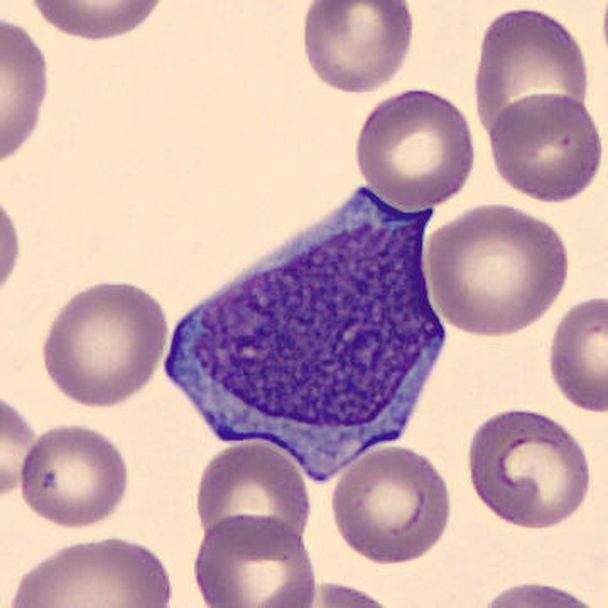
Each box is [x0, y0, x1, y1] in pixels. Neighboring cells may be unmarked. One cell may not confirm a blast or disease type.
Peripheral blood smear.
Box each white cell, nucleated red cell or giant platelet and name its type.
Myeloblast: [163, 185, 446, 485]